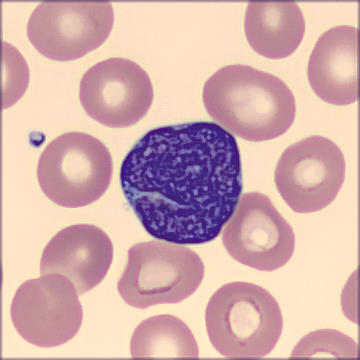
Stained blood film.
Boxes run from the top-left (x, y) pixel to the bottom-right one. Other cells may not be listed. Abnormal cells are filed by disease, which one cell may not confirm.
Undifferentiated blast: (118, 118) to (245, 247)